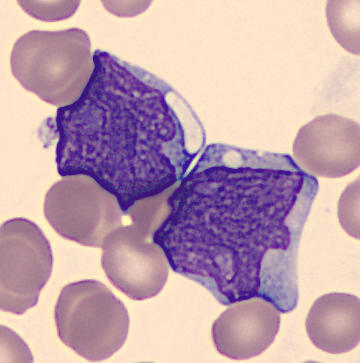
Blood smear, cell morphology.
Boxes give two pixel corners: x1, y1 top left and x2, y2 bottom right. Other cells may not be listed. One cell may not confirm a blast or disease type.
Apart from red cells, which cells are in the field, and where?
Lymphoblast: x1=54 y1=49 x2=203 y2=229
Lymphoblast: x1=151 y1=141 x2=319 y2=313